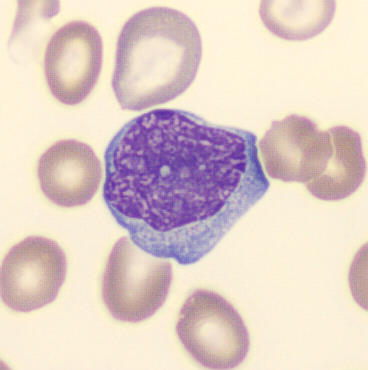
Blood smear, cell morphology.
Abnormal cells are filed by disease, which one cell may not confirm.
The cell is a hyperbasophilic/activated lymphocyte.